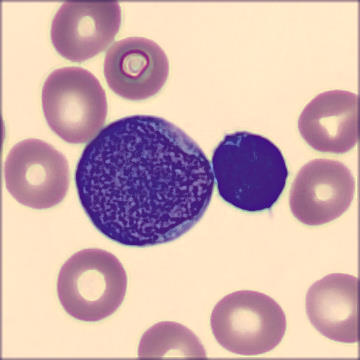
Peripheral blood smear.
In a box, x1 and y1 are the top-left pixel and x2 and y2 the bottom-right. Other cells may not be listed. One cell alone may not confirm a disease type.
Acute promyelocytic leukemia (AML-M3) cell: x1=72 y1=114 x2=215 y2=250